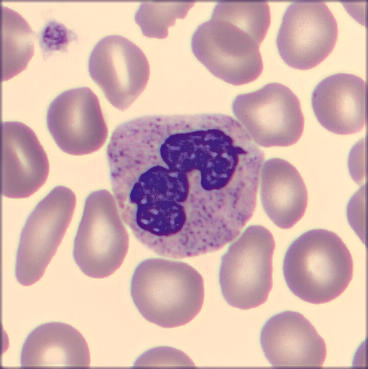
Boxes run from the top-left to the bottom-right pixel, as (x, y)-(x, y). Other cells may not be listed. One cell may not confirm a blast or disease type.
Microscope photo of a blood film.
Neutrophil: (106, 111)-(263, 260)